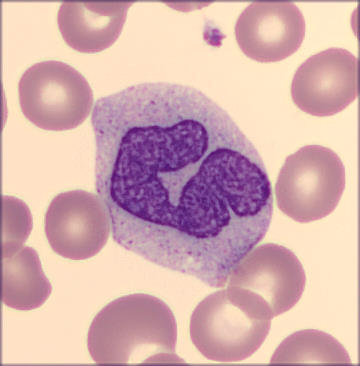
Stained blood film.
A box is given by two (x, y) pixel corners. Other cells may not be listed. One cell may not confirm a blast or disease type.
Monocyte: (92, 75)-(272, 287)